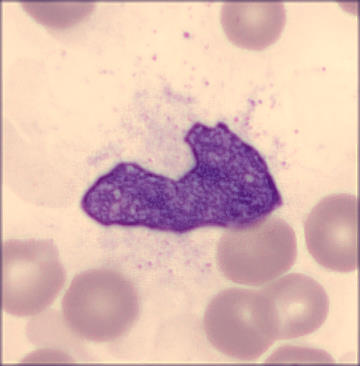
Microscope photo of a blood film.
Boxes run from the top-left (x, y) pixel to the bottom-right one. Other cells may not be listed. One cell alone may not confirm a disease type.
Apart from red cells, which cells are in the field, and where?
Lysed cell: (83, 121) to (276, 270)